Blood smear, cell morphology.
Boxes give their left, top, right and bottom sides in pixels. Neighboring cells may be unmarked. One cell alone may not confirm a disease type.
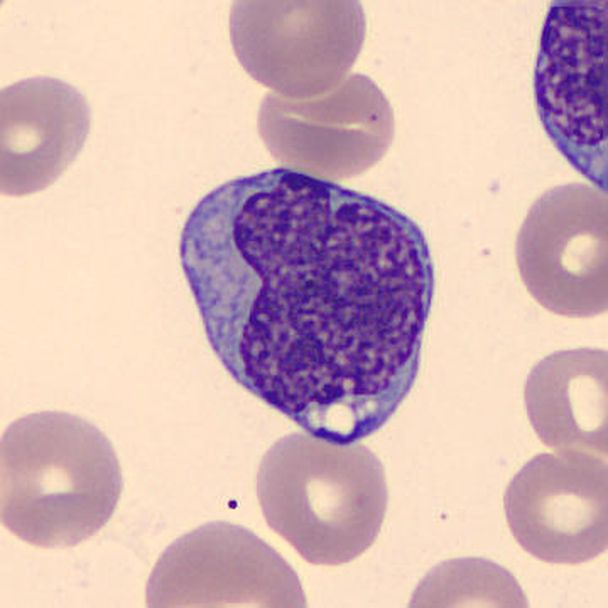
left=177, top=166, right=441, bottom=445: monoblast